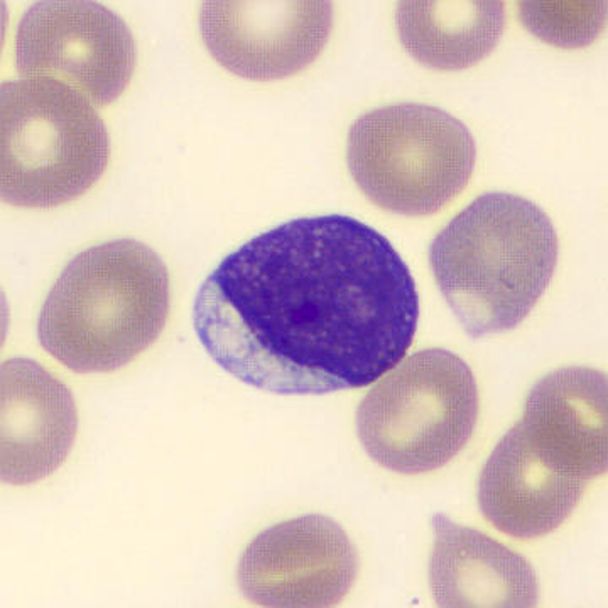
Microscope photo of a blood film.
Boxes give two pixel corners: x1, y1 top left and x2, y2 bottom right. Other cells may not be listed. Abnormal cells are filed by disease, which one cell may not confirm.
Undifferentiated blast: x1=189 y1=206 x2=426 y2=400